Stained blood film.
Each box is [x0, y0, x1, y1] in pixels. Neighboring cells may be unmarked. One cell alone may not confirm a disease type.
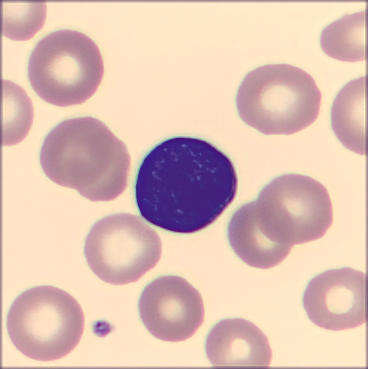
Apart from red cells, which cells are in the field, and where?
Lymphoblast: [132, 133, 238, 234]